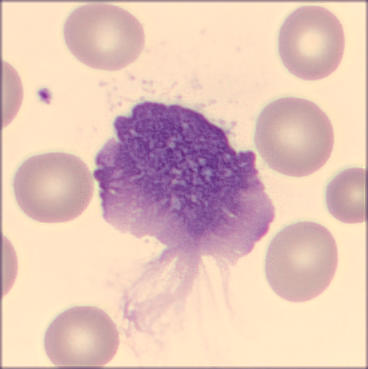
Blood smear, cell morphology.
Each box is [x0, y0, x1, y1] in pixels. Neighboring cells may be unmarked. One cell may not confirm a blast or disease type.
Lysed cell: [93, 98, 271, 264]